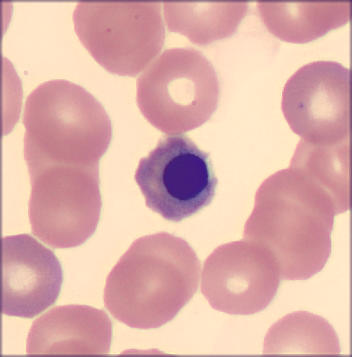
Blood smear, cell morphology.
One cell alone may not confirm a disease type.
The cell is an erythroblast.